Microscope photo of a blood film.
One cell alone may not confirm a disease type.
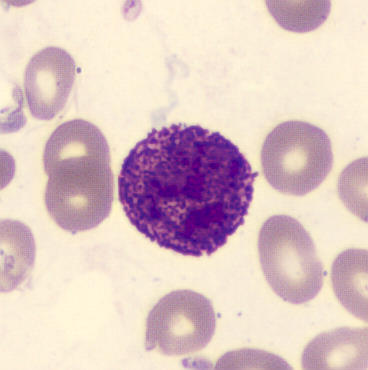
The cell is a basophil.